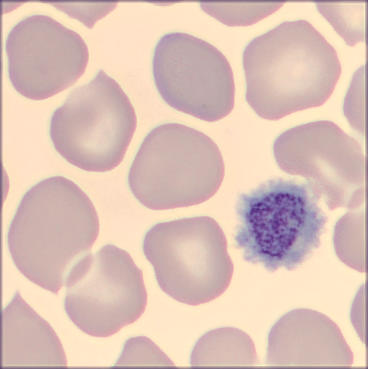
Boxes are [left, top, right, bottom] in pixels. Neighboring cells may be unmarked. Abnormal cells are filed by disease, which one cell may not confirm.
Stained blood film.
Giant platelet: [231, 178, 325, 271]